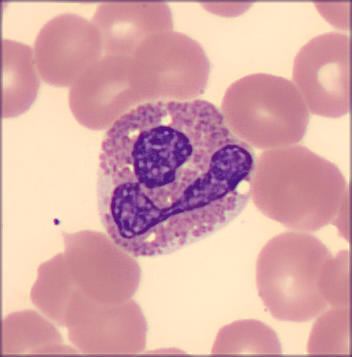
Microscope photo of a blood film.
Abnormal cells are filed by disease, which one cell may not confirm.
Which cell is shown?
The cell is an eosinophil.